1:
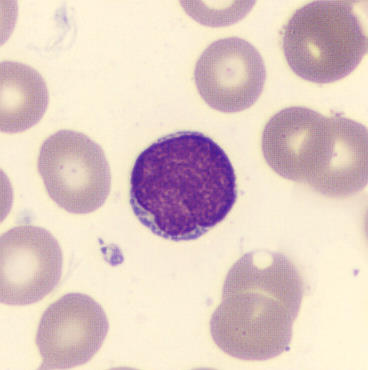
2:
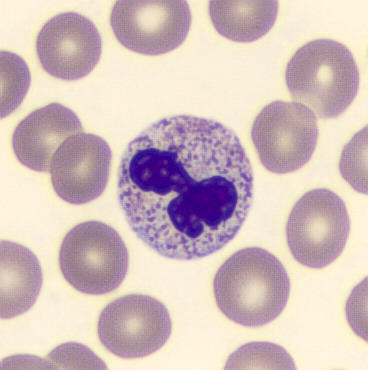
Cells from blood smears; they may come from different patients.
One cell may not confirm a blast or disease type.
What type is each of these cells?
1: mantle cell lymphoma cell
2: neutrophil